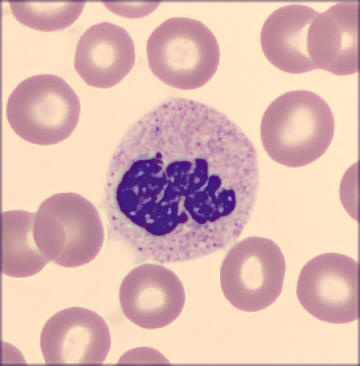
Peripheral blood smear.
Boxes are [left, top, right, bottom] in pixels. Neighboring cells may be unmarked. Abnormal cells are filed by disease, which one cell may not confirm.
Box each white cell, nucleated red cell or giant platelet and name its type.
Neutrophil: [101, 96, 260, 264]